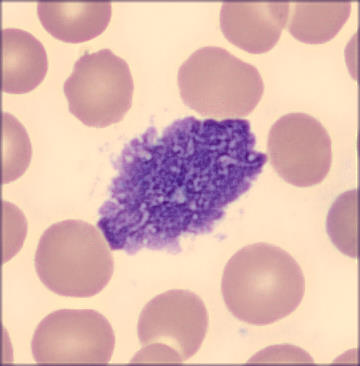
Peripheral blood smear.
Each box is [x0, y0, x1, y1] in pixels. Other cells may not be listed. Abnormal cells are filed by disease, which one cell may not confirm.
[95, 114, 266, 257]: lysed cell